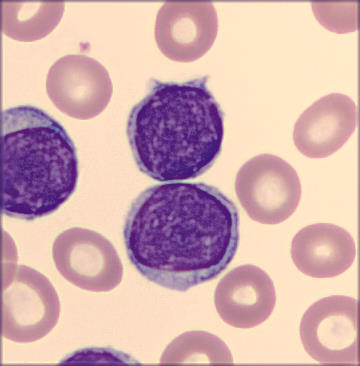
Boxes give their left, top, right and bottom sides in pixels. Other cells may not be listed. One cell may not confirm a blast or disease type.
Stained blood film.
3 cells are marked: chronic lymphocytic leukemia cell (3).
left=0, top=104, right=79, bottom=218: chronic lymphocytic leukemia cell
left=122, top=179, right=240, bottom=291: chronic lymphocytic leukemia cell
left=124, top=76, right=225, bottom=183: chronic lymphocytic leukemia cell